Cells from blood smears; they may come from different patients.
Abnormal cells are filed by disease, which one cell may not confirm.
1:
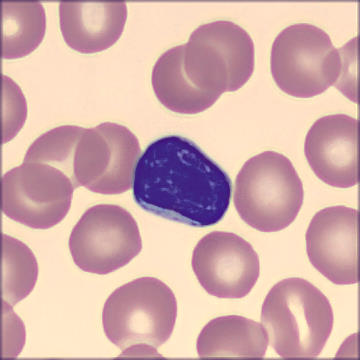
Chronic lymphocytic leukemia cell.
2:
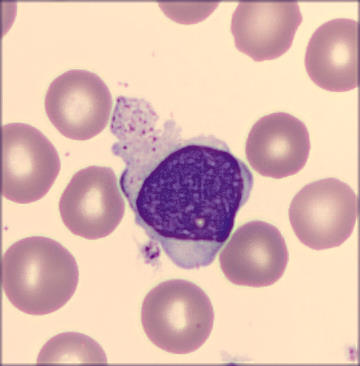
Large granular lymphocyte.